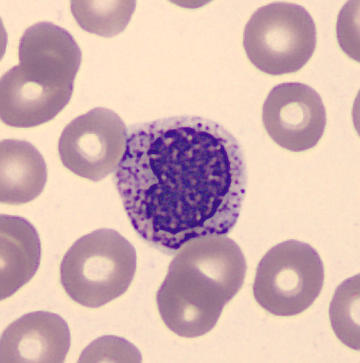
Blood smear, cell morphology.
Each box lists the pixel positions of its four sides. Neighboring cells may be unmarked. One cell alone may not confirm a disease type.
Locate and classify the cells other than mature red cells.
Metamyelocyte: left=113, top=113, right=248, bottom=253